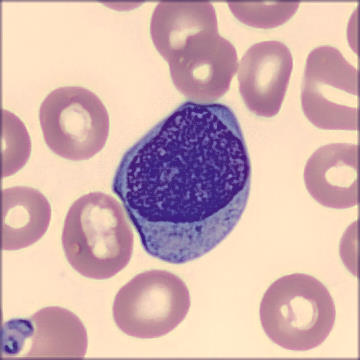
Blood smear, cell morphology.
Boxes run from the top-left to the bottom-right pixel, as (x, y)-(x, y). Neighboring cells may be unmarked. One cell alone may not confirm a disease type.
Myeloblast: (112, 100)-(254, 264)